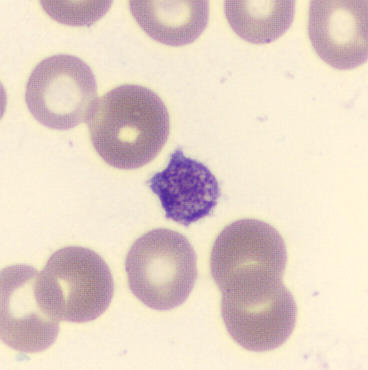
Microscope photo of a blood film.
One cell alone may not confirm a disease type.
The cell is a giant platelet.